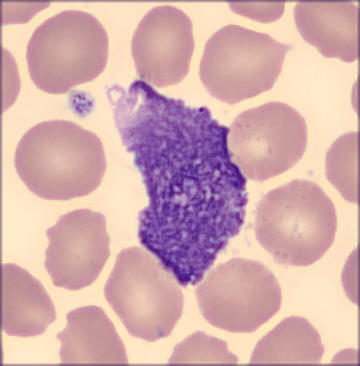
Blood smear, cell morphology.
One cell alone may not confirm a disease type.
Classified as a lysed cell.